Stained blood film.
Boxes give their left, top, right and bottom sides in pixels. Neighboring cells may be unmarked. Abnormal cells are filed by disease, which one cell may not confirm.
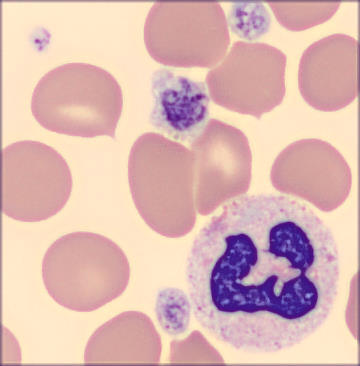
Giant platelet: left=143, top=54, right=221, bottom=141